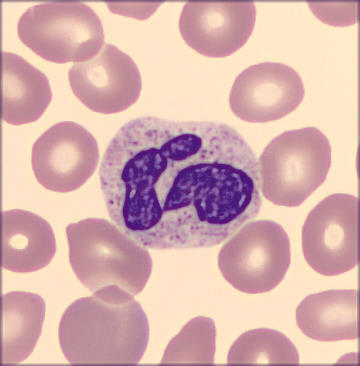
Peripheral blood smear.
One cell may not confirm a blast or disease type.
The cell is a neutrophil.